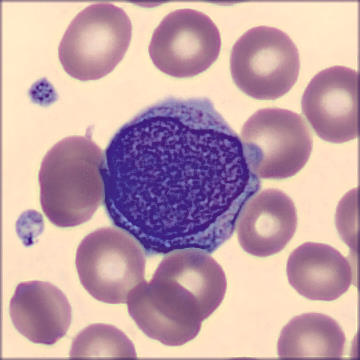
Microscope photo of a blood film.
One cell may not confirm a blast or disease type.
This is an acute promyelocytic leukemia (AML-M3) cell.